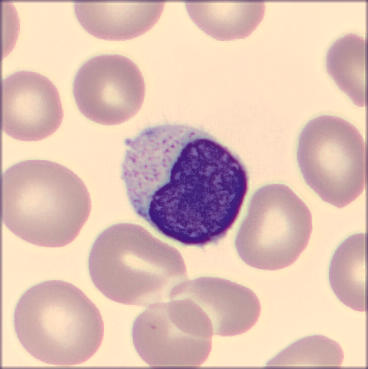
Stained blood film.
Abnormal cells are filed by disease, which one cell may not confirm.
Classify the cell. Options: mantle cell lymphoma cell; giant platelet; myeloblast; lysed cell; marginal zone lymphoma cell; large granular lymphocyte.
Large granular lymphocyte.